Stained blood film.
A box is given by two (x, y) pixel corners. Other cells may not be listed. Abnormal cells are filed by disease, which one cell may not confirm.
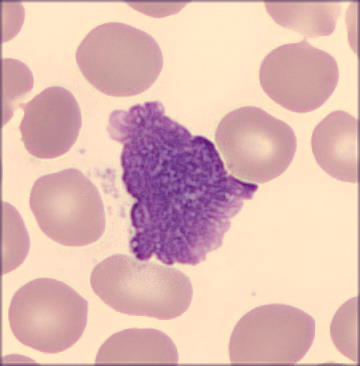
(115, 101)-(255, 268): lysed cell